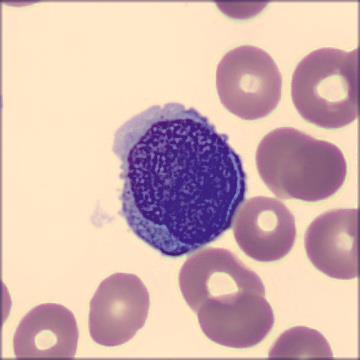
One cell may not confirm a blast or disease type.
Blood smear, cell morphology.
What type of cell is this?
Acute promyelocytic leukemia (AML-M3) cell.